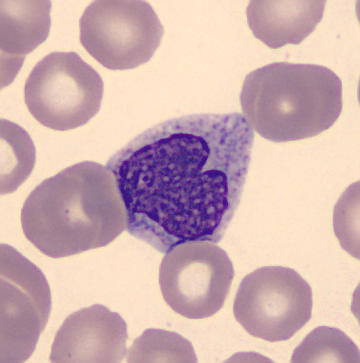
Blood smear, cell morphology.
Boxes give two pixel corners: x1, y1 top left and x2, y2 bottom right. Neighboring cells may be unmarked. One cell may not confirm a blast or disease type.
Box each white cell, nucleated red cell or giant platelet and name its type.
Metamyelocyte: x1=107 y1=111 x2=254 y2=256